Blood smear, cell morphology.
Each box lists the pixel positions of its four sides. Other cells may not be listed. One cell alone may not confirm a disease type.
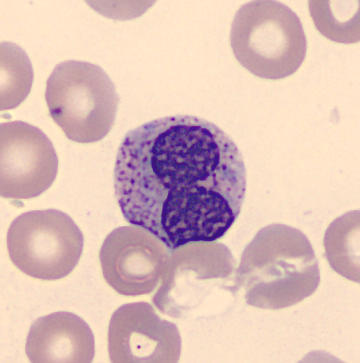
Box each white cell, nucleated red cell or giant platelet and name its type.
Metamyelocyte: left=112, top=110, right=248, bottom=249